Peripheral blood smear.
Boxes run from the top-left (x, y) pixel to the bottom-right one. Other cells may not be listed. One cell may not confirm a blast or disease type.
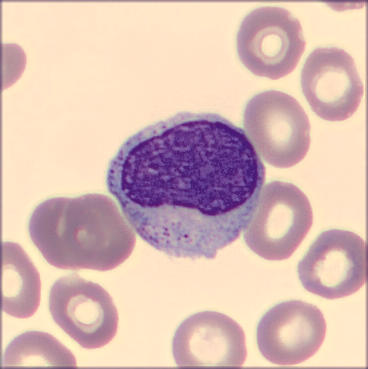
Large granular lymphocyte: (106, 107) to (265, 259)